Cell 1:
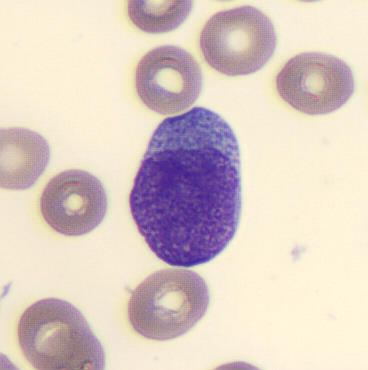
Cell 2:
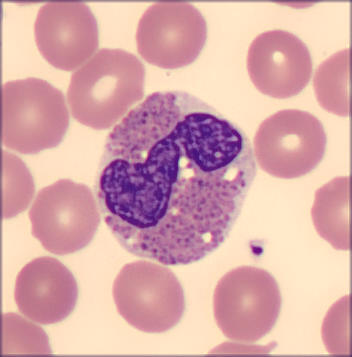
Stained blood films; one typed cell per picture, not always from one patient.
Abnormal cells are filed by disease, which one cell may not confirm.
Cell 1: myeloblast
Cell 2: eosinophil